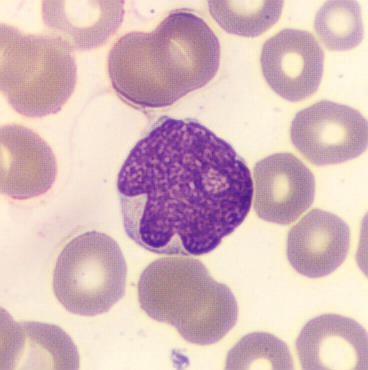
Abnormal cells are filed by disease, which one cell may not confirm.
Blood smear, cell morphology.
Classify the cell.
Myeloblast.